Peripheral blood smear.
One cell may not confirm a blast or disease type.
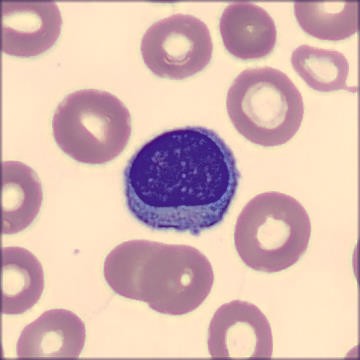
Classified as a lymphocyte.